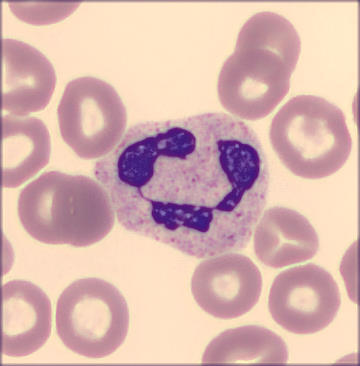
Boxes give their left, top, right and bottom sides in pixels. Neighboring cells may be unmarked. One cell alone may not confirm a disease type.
Blood smear, cell morphology.
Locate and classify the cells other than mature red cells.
Neutrophil: left=97, top=111, right=271, bottom=260